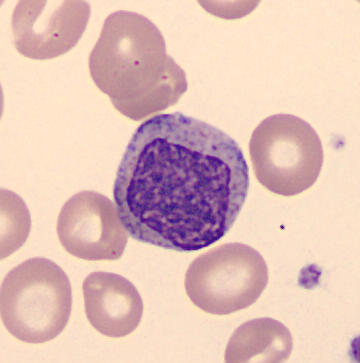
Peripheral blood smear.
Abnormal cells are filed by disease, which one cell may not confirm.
This is a myelocyte.